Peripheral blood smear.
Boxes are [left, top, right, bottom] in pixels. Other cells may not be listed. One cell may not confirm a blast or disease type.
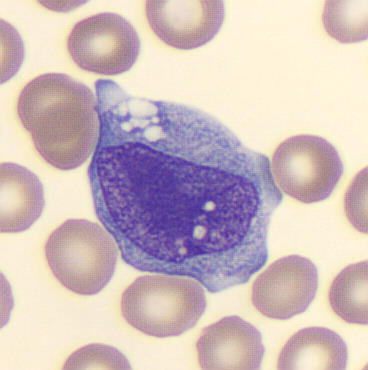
[84, 87, 280, 297]: monoblast